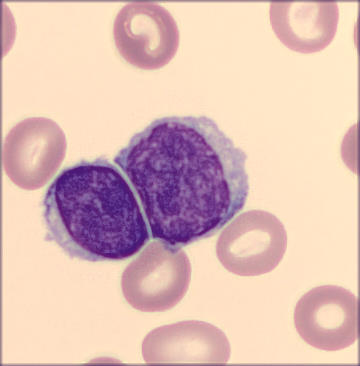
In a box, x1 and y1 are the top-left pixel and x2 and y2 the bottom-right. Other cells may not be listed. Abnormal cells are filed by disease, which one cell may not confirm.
Microscope photo of a blood film.
x1=41 y1=157 x2=146 y2=263: chronic lymphocytic leukemia cell
x1=117 y1=113 x2=249 y2=246: chronic lymphocytic leukemia cell